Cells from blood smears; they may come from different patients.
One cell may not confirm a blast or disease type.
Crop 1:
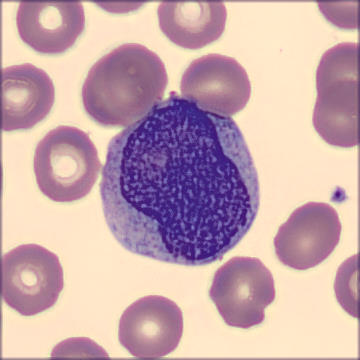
Acute promyelocytic leukemia (AML-M3) cell.
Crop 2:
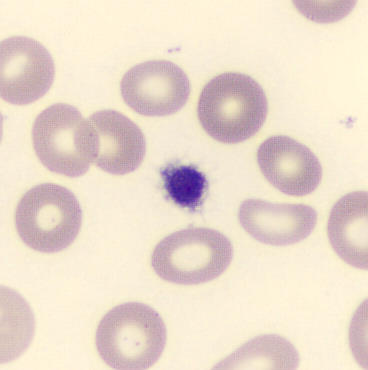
Giant platelet.